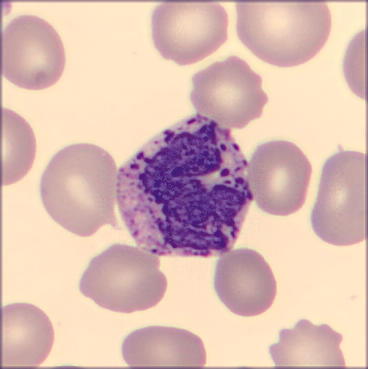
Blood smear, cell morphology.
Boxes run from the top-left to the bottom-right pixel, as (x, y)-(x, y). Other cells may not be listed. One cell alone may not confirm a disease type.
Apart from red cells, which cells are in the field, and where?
Basophil: (112, 115)-(253, 260)